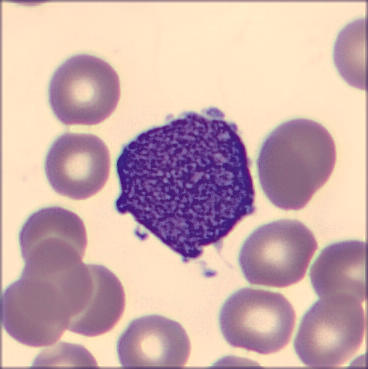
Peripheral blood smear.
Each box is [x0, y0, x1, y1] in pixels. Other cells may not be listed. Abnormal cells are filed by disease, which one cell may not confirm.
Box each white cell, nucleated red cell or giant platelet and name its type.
Lymphoblast: [113, 106, 255, 260]